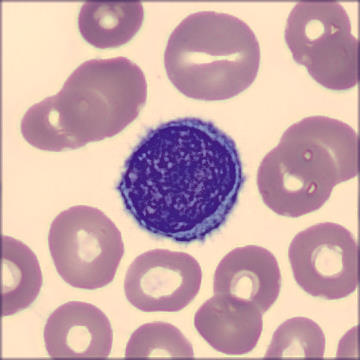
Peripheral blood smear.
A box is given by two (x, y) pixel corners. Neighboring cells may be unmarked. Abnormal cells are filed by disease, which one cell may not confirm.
(116, 114)-(247, 244): mantle cell lymphoma cell